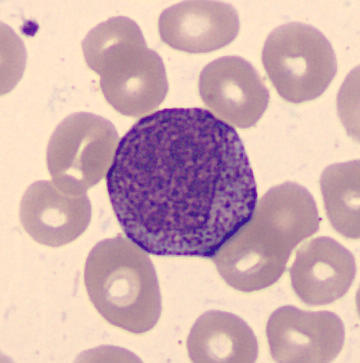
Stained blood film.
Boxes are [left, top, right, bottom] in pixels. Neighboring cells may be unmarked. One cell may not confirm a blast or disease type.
[104, 106, 258, 258]: promyelocyte